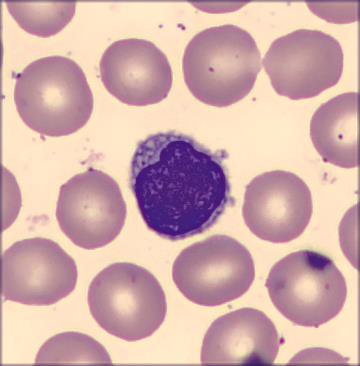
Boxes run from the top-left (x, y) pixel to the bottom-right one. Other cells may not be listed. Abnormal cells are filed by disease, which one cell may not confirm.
Blood smear, cell morphology.
Large granular lymphocyte: (128, 128) to (231, 241)